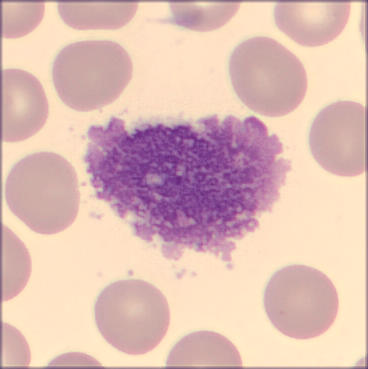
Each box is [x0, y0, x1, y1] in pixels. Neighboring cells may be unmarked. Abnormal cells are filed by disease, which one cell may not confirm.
Peripheral blood smear.
Lysed cell: [83, 111, 289, 260]